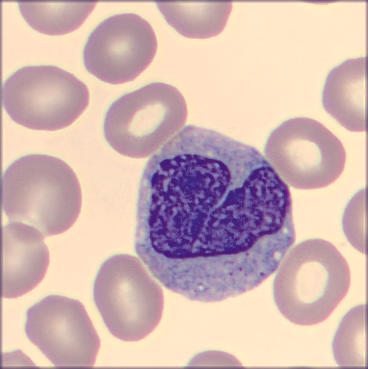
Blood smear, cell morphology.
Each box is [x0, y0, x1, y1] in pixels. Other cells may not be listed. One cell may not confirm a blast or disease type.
Monocyte: [131, 124, 297, 304]